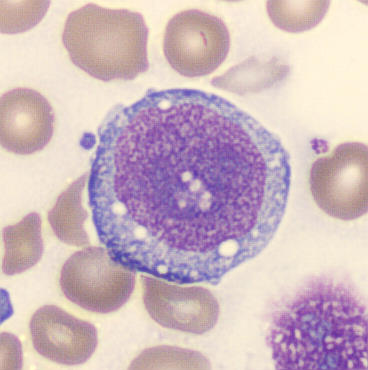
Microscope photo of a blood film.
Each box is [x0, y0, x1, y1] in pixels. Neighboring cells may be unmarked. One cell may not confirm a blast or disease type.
[85, 84, 292, 291]: monoblast